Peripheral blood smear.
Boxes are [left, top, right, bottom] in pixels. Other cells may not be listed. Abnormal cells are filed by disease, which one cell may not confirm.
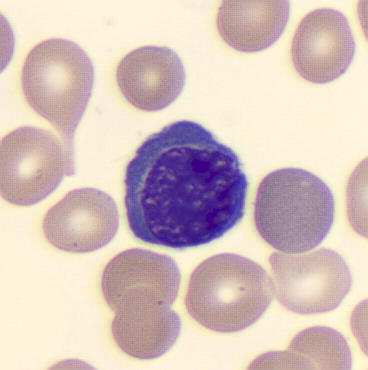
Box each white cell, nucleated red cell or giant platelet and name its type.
Erythroblast: [121, 116, 251, 252]